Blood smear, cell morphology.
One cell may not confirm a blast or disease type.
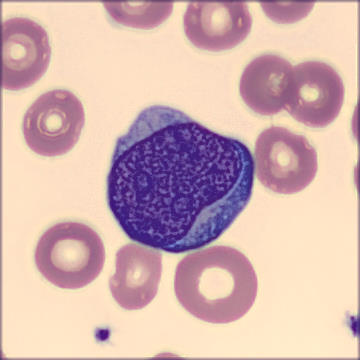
Cell type: lymphoblast.